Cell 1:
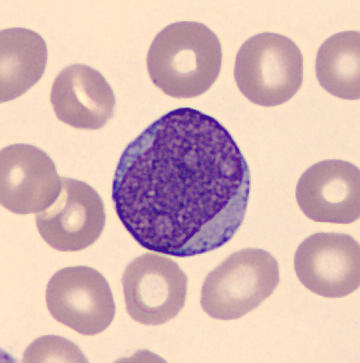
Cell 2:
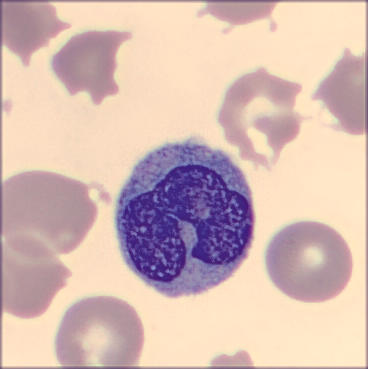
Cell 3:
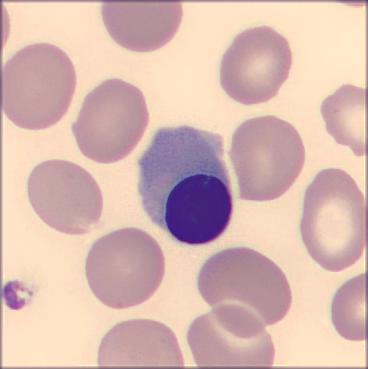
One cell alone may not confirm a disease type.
Separate pictures from peripheral blood smears.
Cell 1: myeloblast
Cell 2: monocyte
Cell 3: erythroblast